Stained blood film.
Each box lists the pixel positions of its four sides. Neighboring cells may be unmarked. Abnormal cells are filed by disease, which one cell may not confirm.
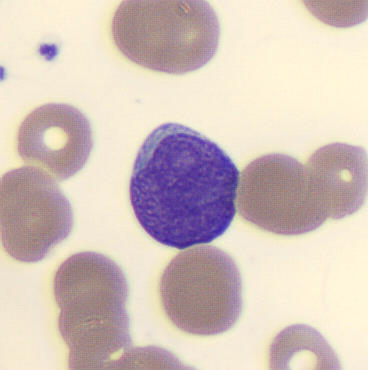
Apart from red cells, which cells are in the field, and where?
Undifferentiated blast: left=125, top=117, right=242, bottom=252